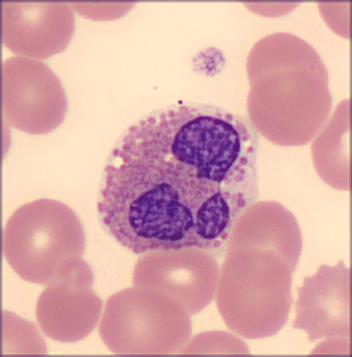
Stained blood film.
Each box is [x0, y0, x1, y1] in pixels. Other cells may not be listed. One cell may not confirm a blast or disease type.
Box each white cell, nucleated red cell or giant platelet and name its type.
Eosinophil: [96, 99, 260, 253]